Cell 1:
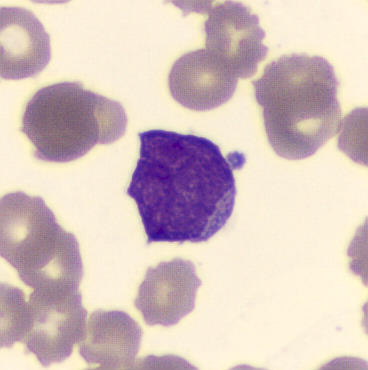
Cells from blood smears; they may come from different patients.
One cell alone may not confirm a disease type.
Acute promyelocytic leukemia (AML-M3) cell.
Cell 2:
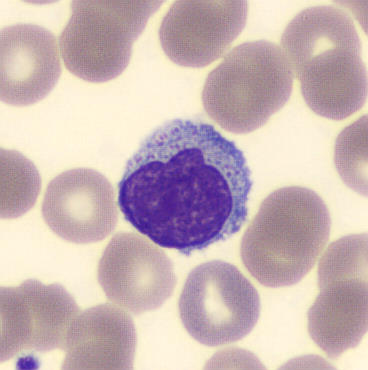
Large granular lymphocyte.